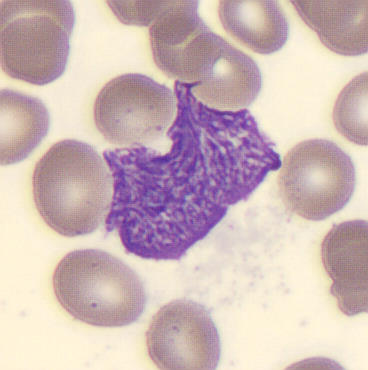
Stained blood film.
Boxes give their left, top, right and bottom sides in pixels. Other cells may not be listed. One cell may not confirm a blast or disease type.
Lysed cell: left=100, top=86, right=278, bottom=262